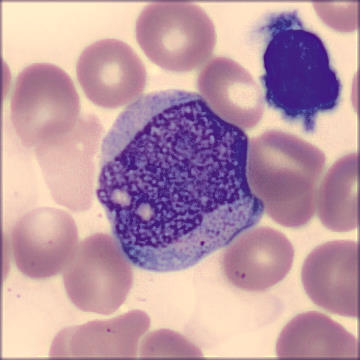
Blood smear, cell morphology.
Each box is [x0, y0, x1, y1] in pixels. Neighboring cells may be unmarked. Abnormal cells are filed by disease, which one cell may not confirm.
Acute promyelocytic leukemia (AML-M3) cell: [95, 89, 259, 274]